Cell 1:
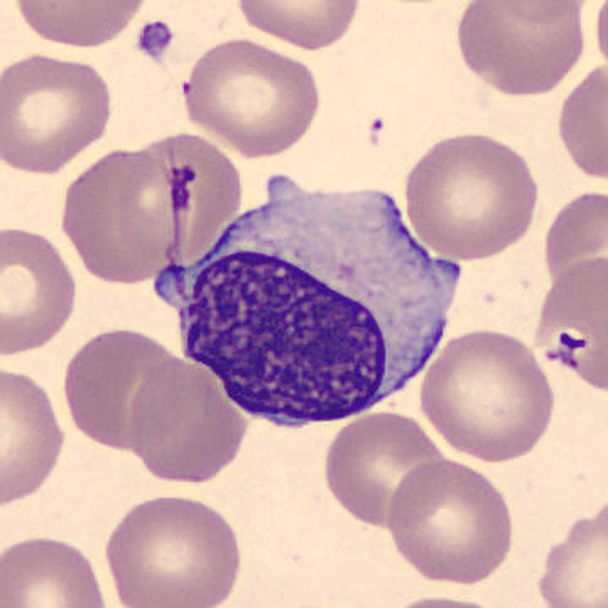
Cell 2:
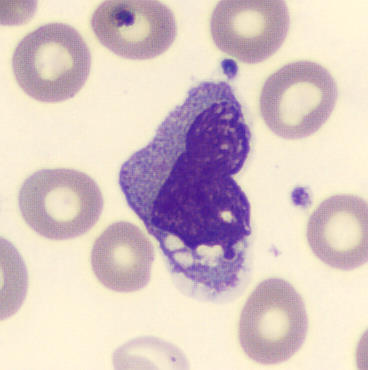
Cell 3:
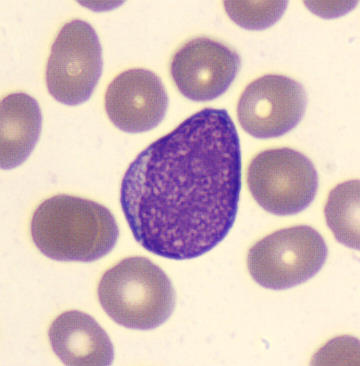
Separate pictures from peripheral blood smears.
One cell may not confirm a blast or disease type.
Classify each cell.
Cell 1: marginal zone lymphoma cell
Cell 2: monocyte
Cell 3: mantle cell lymphoma cell